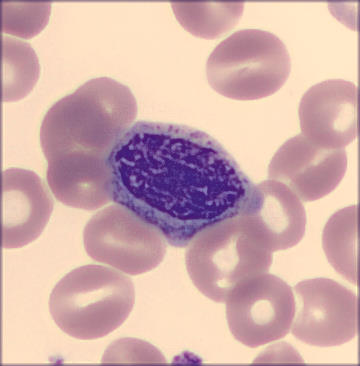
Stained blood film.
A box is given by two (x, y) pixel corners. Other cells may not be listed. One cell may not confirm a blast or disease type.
Myelocyte: (102, 117)-(254, 248)